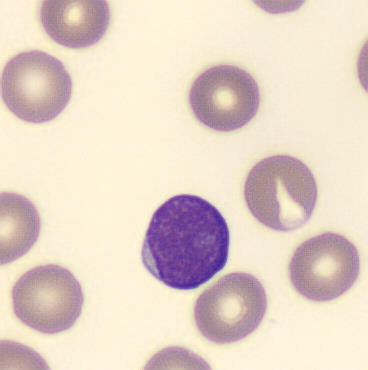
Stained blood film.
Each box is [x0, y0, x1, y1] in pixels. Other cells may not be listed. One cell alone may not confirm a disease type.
[140, 191, 232, 292]: undifferentiated blast